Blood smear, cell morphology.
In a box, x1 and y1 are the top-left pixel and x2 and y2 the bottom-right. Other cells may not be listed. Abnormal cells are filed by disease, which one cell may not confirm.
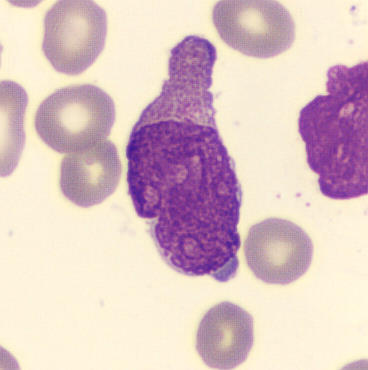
x1=124 y1=31 x2=245 y2=254: acute promyelocytic leukemia (AML-M3) cell